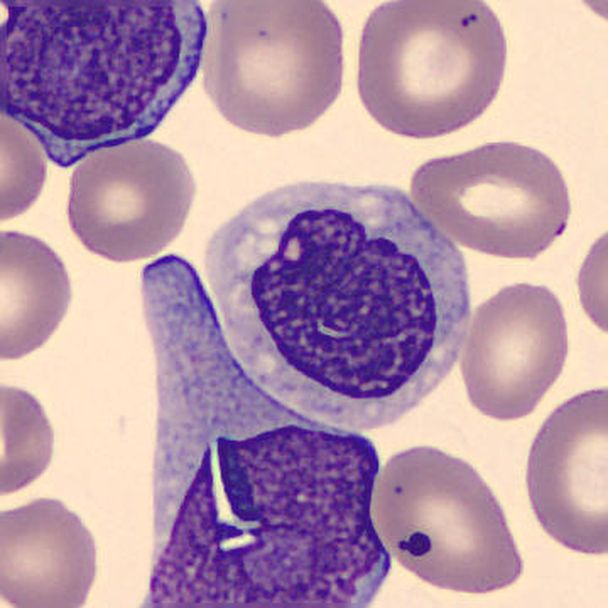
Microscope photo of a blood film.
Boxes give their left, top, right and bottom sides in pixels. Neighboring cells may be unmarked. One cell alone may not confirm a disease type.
3 cells are marked: monocyte (2) and myeloblast (1).
Monocyte: left=0, top=0, right=231, bottom=168
Myeloblast: left=129, top=396, right=405, bottom=592
Monocyte: left=198, top=145, right=478, bottom=433